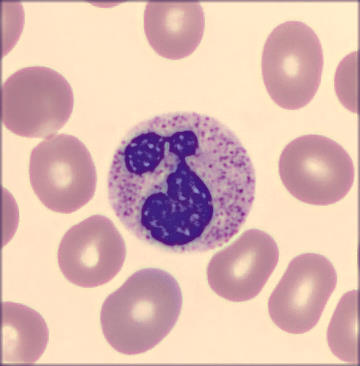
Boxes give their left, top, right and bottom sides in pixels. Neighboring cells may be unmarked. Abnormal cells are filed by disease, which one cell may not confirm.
Microscope photo of a blood film.
Neutrophil: left=105, top=107, right=256, bottom=254